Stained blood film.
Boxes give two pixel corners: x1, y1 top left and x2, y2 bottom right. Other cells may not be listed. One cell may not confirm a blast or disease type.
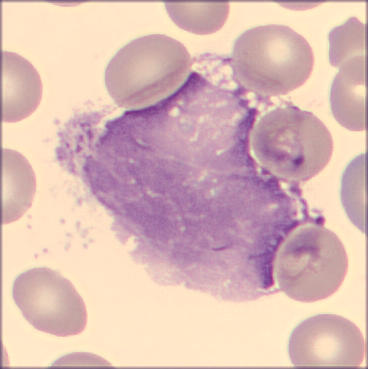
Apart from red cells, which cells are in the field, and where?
Lysed cell: x1=84 y1=49 x2=306 y2=305